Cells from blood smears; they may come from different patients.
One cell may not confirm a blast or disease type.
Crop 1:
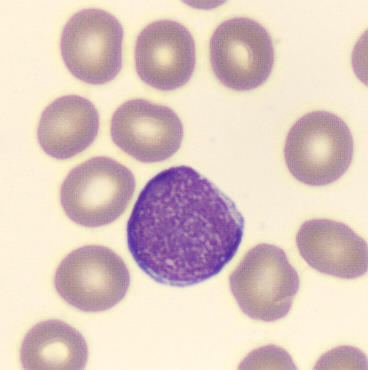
Undifferentiated blast.
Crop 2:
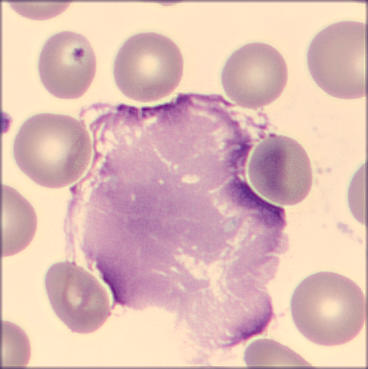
Lysed cell.